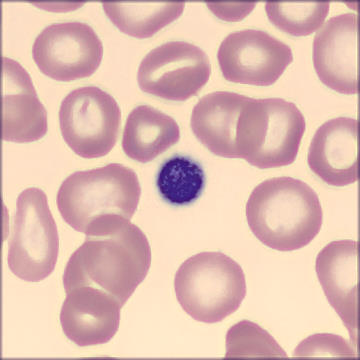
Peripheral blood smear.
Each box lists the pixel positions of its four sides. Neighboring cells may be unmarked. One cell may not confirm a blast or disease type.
Giant platelet: left=153, top=153, right=208, bottom=207